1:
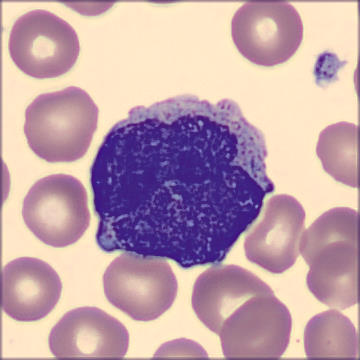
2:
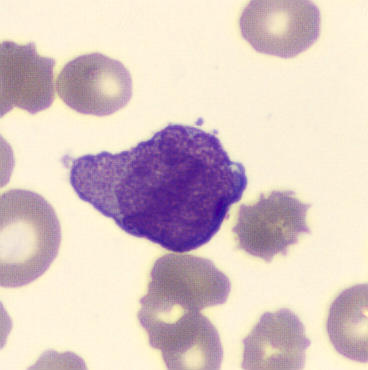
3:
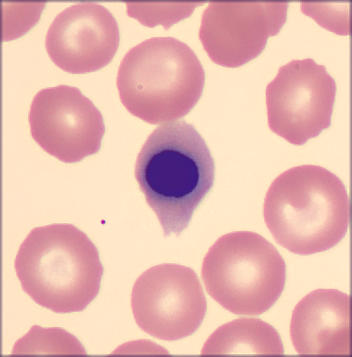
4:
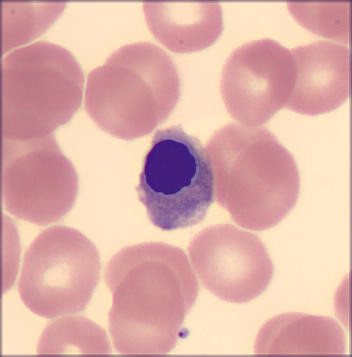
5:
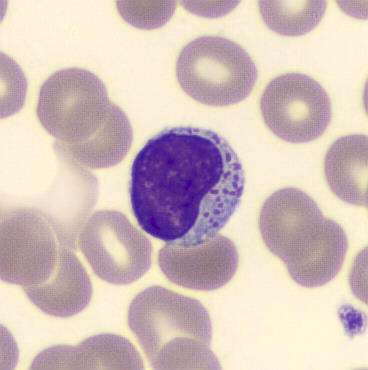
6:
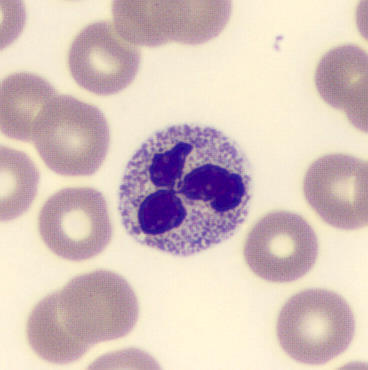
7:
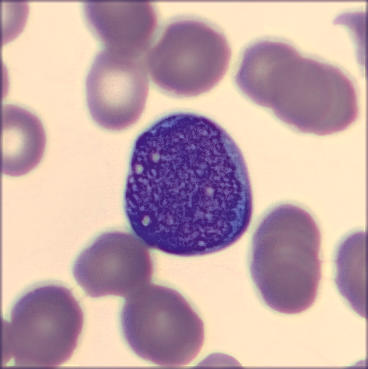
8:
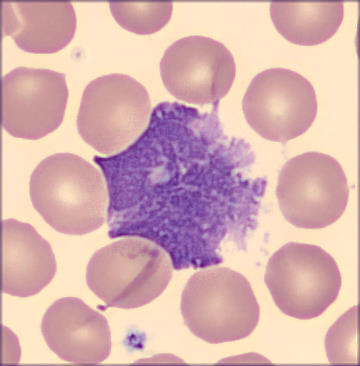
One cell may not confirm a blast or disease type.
Stained blood films; one typed cell per picture, not always from one patient.
1: acute promyelocytic leukemia (AML-M3) cell
2: acute promyelocytic leukemia (AML-M3) cell
3: erythroblast
4: erythroblast
5: large granular lymphocyte
6: neutrophil
7: lymphoblast
8: lysed cell